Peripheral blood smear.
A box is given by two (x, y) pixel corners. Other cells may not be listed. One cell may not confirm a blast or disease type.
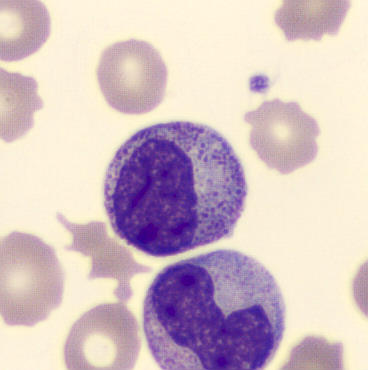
(99, 118)-(249, 259): myelocyte
(130, 231)-(329, 370): neutrophil